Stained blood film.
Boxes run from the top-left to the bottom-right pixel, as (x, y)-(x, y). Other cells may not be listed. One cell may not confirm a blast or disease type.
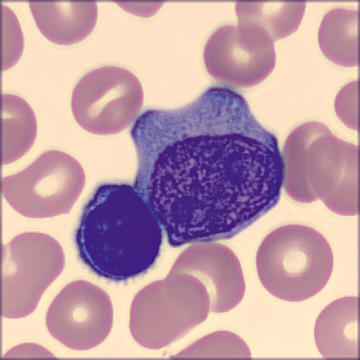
Chronic lymphocytic leukemia cell: (73, 178)-(163, 282)
Chronic lymphocytic leukemia cell: (132, 86)-(285, 246)